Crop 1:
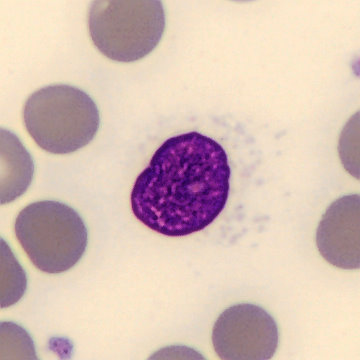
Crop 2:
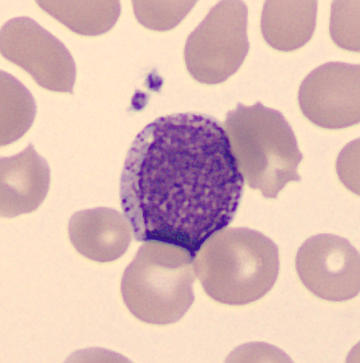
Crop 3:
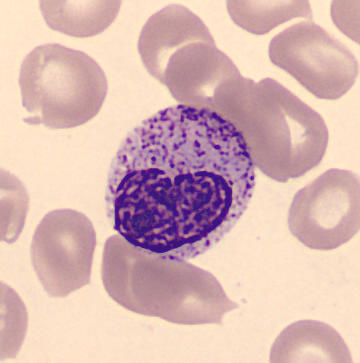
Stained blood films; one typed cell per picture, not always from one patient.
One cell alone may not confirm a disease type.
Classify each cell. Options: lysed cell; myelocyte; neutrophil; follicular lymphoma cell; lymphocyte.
Crop 1: lysed cell
Crop 2: myelocyte
Crop 3: myelocyte